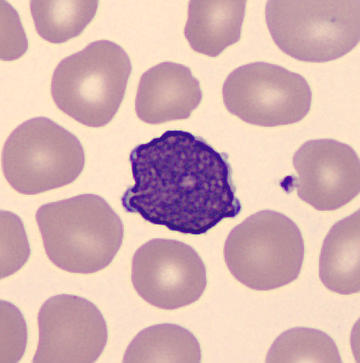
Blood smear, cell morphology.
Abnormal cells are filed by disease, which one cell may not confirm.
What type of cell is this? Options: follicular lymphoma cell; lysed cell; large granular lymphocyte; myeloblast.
This is a follicular lymphoma cell.